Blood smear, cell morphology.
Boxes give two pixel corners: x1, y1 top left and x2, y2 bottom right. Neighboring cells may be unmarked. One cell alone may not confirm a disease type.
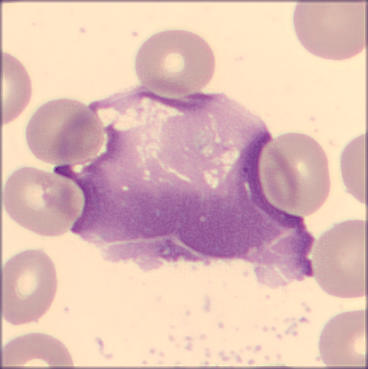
Lysed cell: x1=66 y1=85 x2=307 y2=276